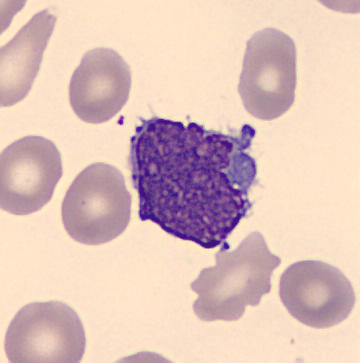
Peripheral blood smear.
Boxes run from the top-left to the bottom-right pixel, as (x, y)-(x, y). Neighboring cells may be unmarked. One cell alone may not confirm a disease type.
Mantle cell lymphoma cell: (126, 114)-(259, 250)